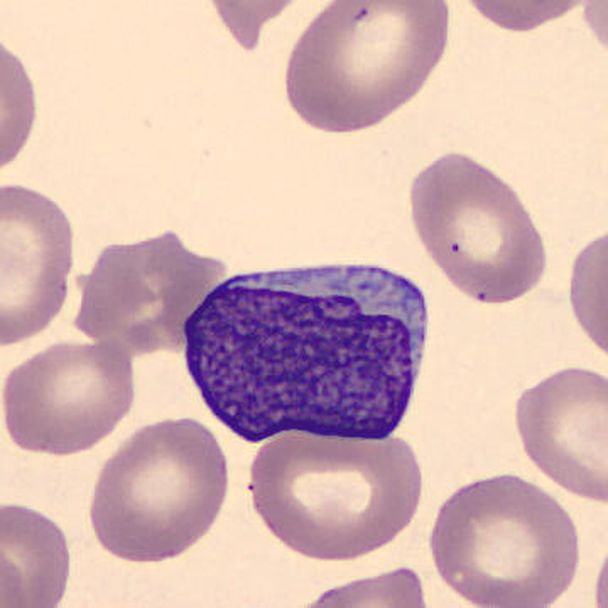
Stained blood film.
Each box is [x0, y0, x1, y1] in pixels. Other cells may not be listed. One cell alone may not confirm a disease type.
Myeloblast: [183, 258, 431, 445]